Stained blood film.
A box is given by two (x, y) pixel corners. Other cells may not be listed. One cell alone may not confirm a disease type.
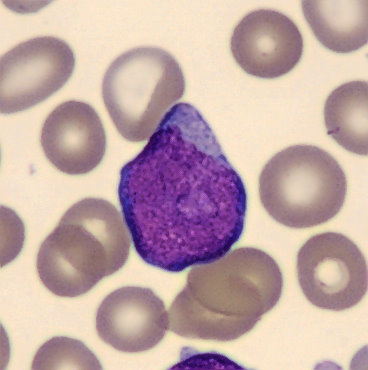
(113, 103)-(251, 273): undifferentiated blast
(139, 345)-(283, 370): myeloblast